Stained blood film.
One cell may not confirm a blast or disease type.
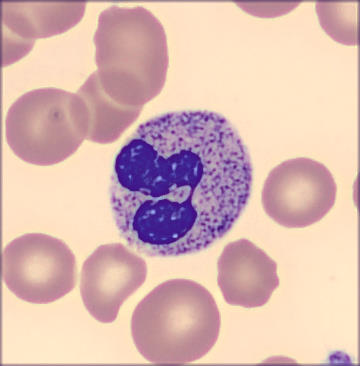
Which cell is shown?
Neutrophil.